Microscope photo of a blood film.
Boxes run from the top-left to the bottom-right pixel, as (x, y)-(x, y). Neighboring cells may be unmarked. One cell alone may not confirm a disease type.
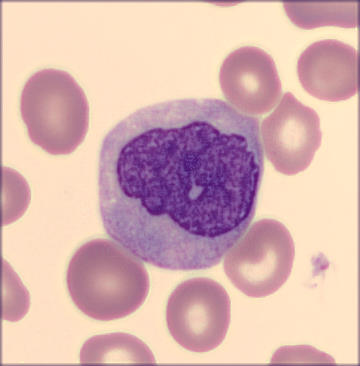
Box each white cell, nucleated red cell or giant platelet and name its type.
Monocyte: (94, 96)-(265, 272)